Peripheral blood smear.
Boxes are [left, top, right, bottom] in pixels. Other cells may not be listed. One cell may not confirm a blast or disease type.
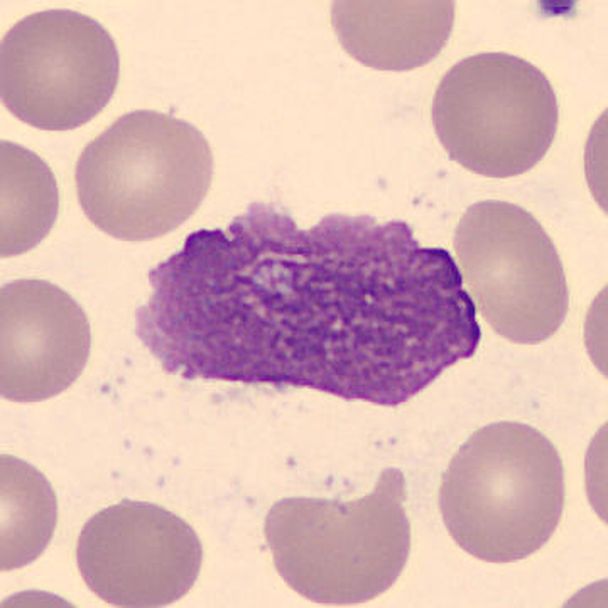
[140, 202, 480, 412]: lysed cell